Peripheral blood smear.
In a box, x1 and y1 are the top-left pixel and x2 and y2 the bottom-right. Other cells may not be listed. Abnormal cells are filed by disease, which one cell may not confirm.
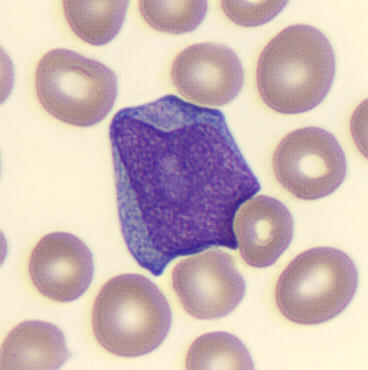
x1=104 y1=90 x2=261 y2=277: myeloblast